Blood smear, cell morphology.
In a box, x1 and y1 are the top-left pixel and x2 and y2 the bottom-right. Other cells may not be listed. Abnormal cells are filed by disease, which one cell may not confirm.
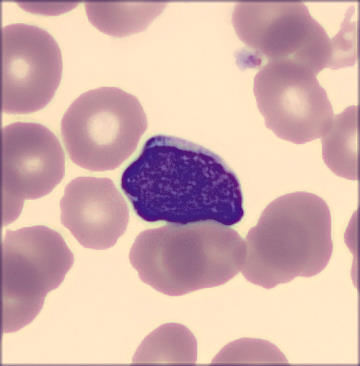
x1=120 y1=133 x2=243 y2=227: follicular lymphoma cell